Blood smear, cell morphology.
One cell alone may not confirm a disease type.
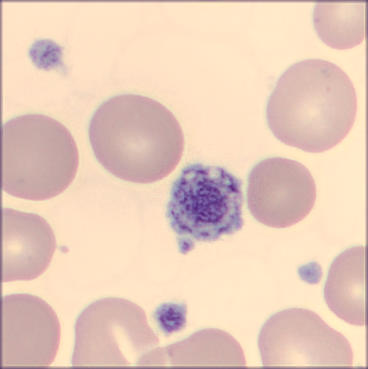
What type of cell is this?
Giant platelet.